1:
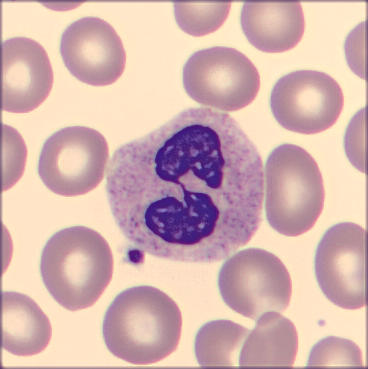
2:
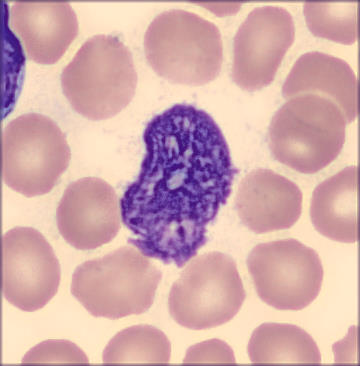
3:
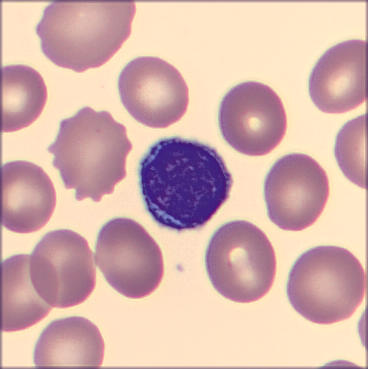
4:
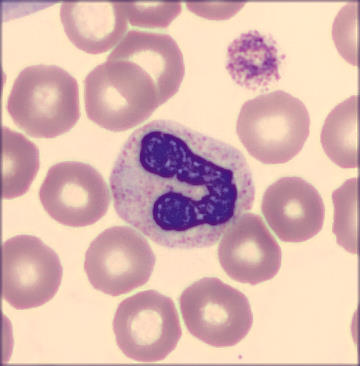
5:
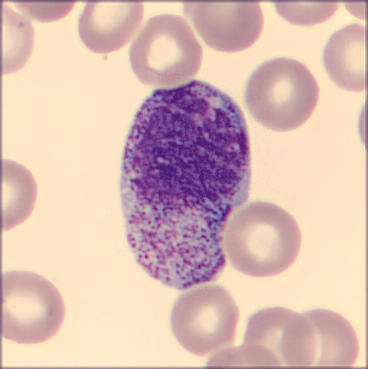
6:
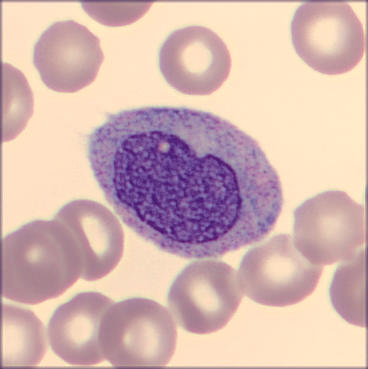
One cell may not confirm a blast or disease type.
Stained blood films; one typed cell per picture, not always from one patient.
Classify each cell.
1: neutrophil
2: lysed cell
3: lymphocyte
4: neutrophil
5: myelocyte
6: monocyte